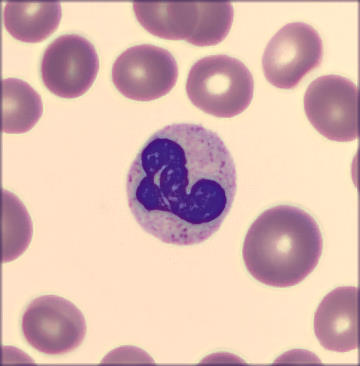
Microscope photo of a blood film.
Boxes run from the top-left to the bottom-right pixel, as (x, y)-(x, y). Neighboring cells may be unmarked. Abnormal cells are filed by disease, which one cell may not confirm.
Neutrophil: (125, 121)-(237, 247)